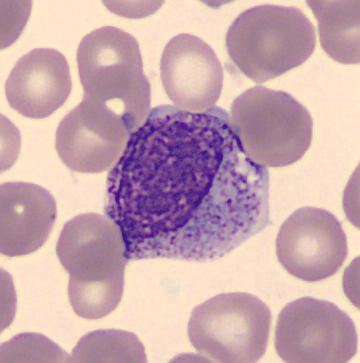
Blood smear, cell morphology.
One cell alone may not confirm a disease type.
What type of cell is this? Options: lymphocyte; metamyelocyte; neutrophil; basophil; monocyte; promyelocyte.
Promyelocyte.